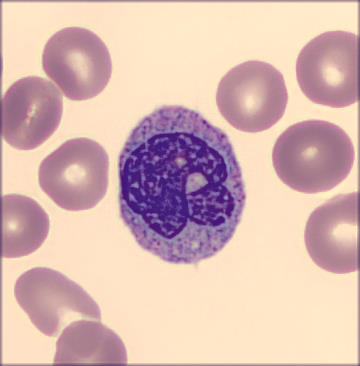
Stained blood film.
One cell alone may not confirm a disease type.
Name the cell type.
Monocyte.